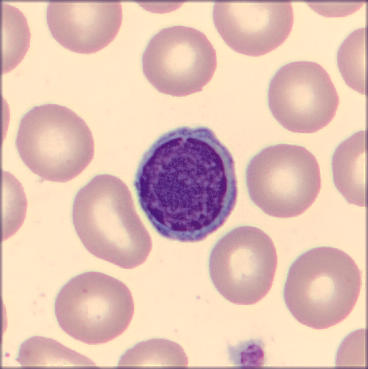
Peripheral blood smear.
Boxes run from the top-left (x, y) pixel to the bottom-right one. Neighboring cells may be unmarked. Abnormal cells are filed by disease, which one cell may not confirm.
(133, 123) to (237, 243): lymphocyte